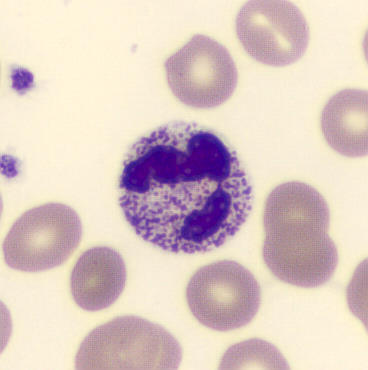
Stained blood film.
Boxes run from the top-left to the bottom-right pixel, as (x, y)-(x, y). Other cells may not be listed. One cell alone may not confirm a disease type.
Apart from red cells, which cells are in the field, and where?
Neutrophil: (114, 118)-(256, 259)